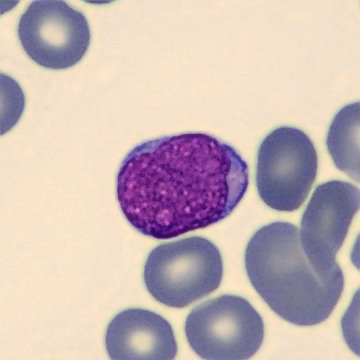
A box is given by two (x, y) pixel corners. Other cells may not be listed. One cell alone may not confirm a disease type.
Peripheral blood smear.
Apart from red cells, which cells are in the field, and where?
Undifferentiated blast: (113, 130)-(252, 240)